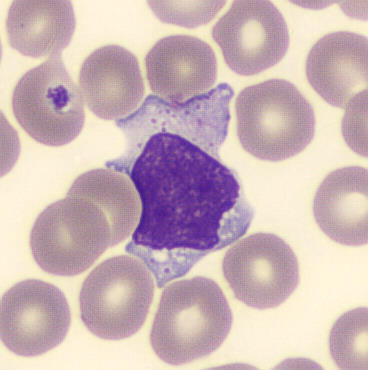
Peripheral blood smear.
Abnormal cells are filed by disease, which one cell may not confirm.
Classified as a large granular lymphocyte.